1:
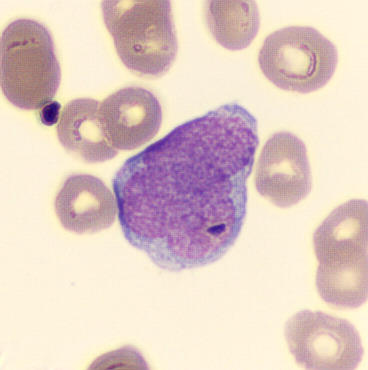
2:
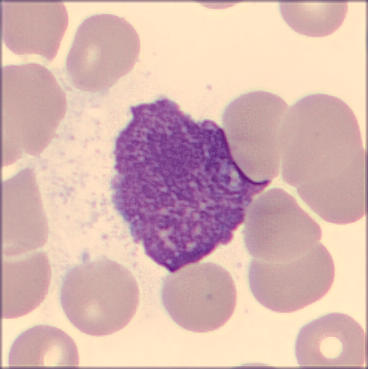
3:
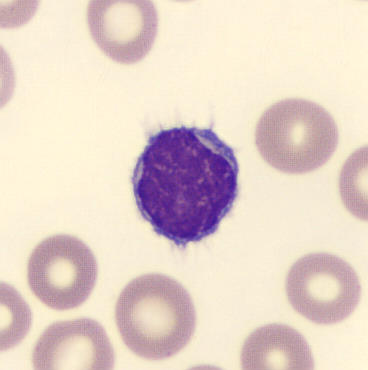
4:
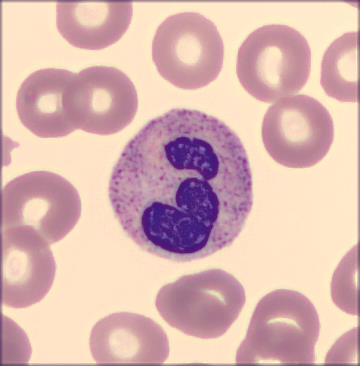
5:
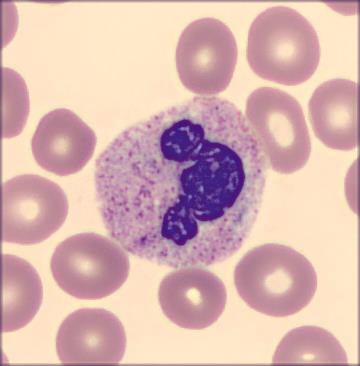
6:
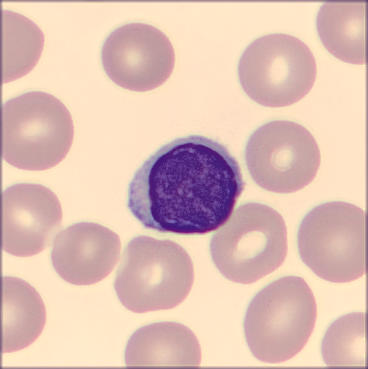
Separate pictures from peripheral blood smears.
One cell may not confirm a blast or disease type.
1: acute promyelocytic leukemia (AML-M3) cell
2: lysed cell
3: lymphocyte
4: neutrophil
5: neutrophil
6: chronic lymphocytic leukemia cell